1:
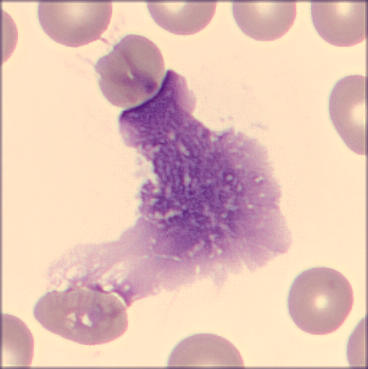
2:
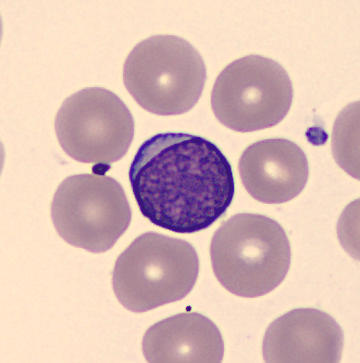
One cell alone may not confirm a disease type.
Cells from blood smears; they may come from different patients.
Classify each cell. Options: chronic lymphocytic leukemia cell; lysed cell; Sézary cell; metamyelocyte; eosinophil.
1: lysed cell
2: chronic lymphocytic leukemia cell